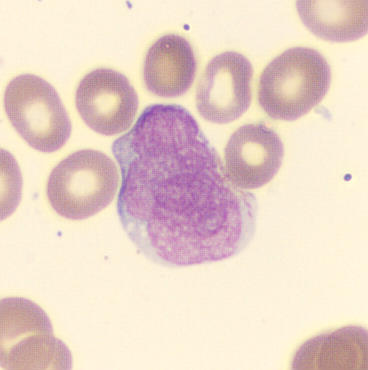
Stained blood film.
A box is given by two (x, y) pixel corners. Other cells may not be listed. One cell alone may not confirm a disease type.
Acute promyelocytic leukemia (AML-M3) cell: (108, 102)-(253, 271)